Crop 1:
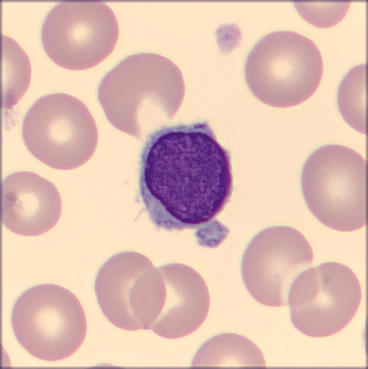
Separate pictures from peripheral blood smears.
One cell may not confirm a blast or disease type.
Lymphocyte.
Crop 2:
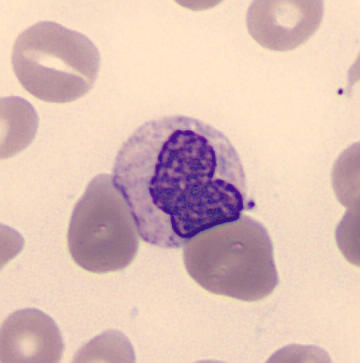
Metamyelocyte.